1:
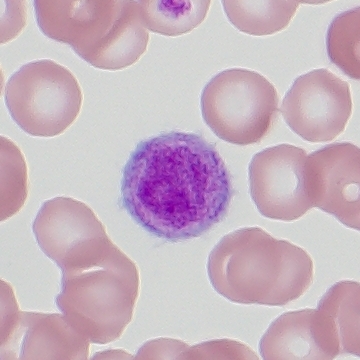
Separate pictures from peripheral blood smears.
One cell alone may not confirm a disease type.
Giant platelet.
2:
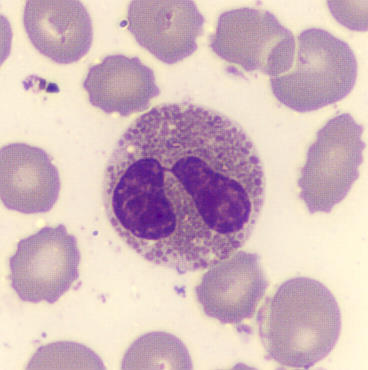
Eosinophil.
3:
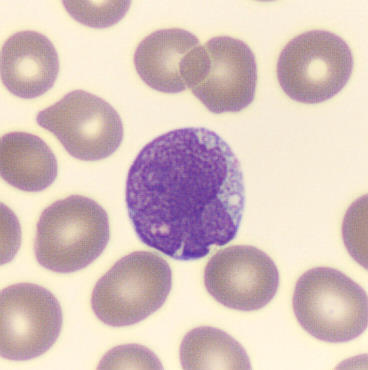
Undifferentiated blast.
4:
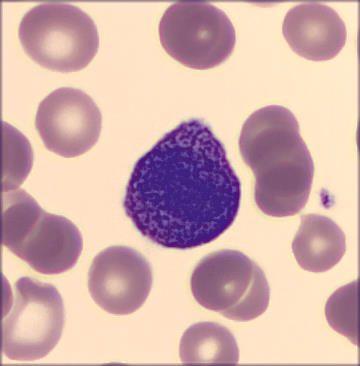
Acute promyelocytic leukemia (AML-M3) cell.
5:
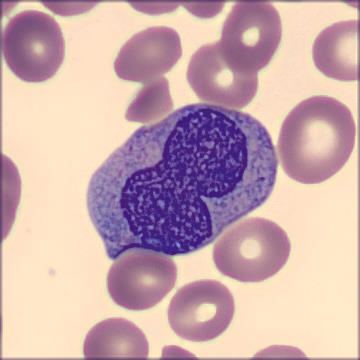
Acute promyelocytic leukemia (AML-M3) cell.
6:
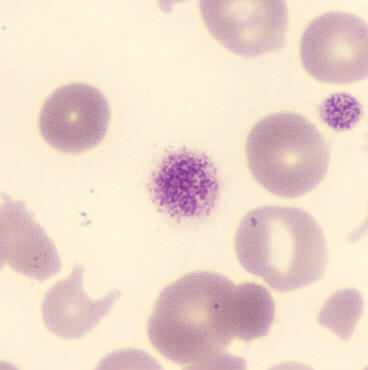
Giant platelet.